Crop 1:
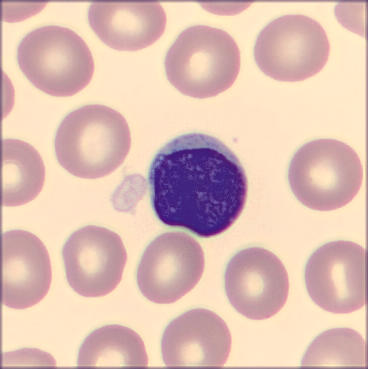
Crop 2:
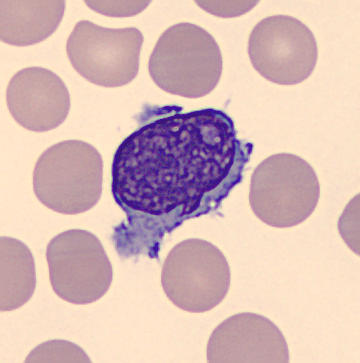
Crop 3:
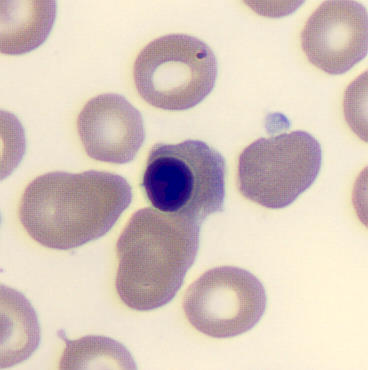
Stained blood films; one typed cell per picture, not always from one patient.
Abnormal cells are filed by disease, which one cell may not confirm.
Crop 1: chronic lymphocytic leukemia cell
Crop 2: mantle cell lymphoma cell
Crop 3: erythroblast